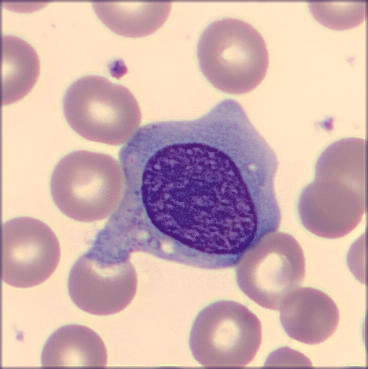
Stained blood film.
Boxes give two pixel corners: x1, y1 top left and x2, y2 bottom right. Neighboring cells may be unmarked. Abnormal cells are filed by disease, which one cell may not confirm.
x1=100 y1=102 x2=283 y2=272: hyperbasophilic/activated lymphocyte